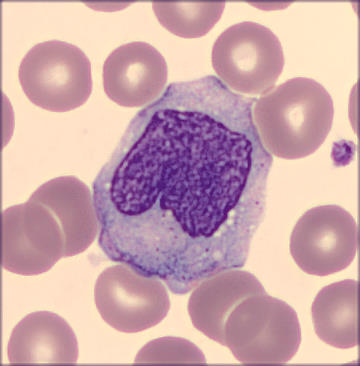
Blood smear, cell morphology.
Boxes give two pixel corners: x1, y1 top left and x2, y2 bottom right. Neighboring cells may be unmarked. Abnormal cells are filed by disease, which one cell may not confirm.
Monocyte: x1=92 y1=76 x2=269 y2=295